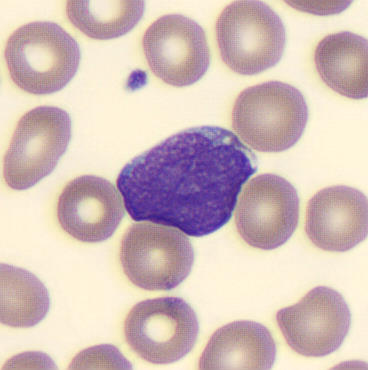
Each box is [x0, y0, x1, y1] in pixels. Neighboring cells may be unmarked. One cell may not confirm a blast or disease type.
Stained blood film.
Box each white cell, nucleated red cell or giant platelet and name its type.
Myeloblast: [115, 120, 259, 240]